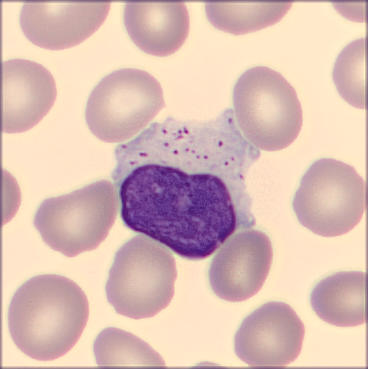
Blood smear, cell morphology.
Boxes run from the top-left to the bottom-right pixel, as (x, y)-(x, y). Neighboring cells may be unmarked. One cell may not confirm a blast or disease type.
(109, 114)-(254, 262): large granular lymphocyte